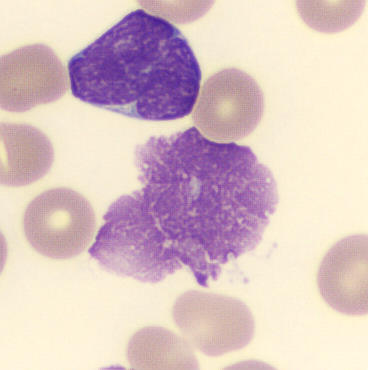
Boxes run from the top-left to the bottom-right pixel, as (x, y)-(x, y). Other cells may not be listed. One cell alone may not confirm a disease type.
Microscope photo of a blood film.
Mantle cell lymphoma cell: (68, 5)-(204, 126)
Lysed cell: (90, 140)-(262, 284)